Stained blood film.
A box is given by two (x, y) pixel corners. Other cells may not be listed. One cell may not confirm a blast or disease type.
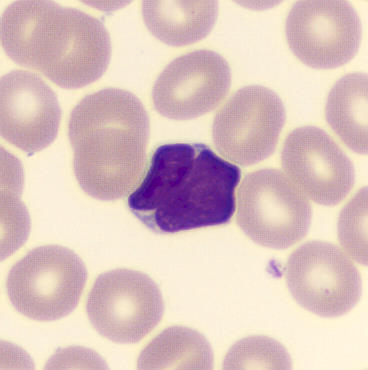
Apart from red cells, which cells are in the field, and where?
Follicular lymphoma cell: (127, 139)-(241, 235)